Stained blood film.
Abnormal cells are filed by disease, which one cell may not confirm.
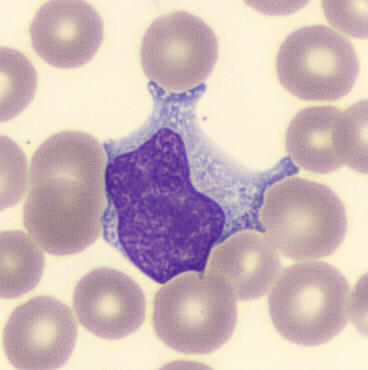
Cell type: hyperbasophilic/activated lymphocyte.